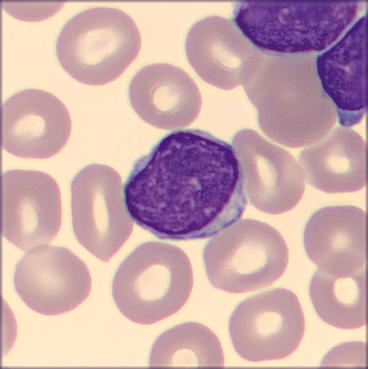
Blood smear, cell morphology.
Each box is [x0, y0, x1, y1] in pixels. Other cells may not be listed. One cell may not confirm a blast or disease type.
Chronic lymphocytic leukemia cell: [124, 127, 244, 242]